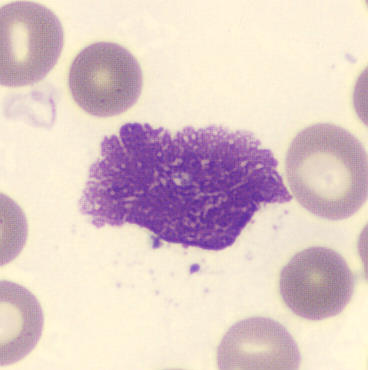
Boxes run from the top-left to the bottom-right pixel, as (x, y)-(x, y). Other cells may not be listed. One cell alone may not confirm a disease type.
Stained blood film.
Lysed cell: (75, 119)-(290, 254)